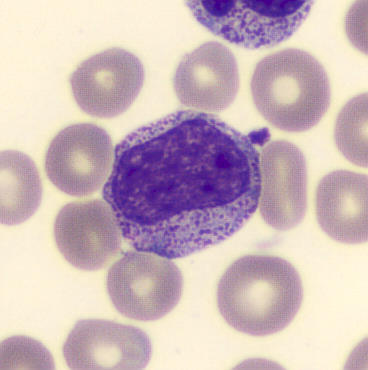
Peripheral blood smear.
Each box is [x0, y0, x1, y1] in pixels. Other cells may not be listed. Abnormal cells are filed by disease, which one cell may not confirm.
[102, 105, 263, 259]: myelocyte